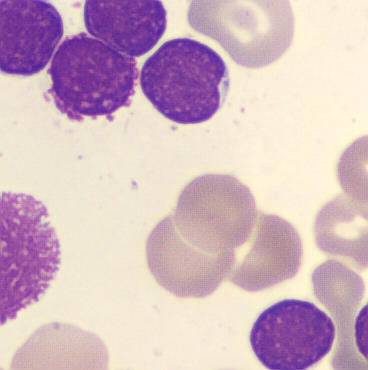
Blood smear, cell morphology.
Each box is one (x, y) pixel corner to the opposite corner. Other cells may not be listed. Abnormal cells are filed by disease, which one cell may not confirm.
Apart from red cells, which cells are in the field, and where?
Follicular lymphoma cell: (0, 0) to (57, 77)
Follicular lymphoma cell: (46, 32) to (138, 123)
Follicular lymphoma cell: (66, 0) to (158, 37)
Follicular lymphoma cell: (138, 35) to (230, 126)
Follicular lymphoma cell: (246, 297) to (335, 369)
5 cells are marked: follicular lymphoma cell (5).